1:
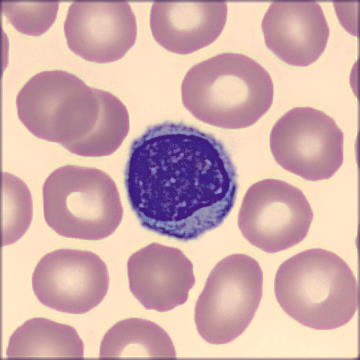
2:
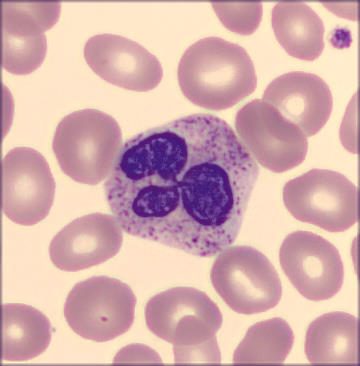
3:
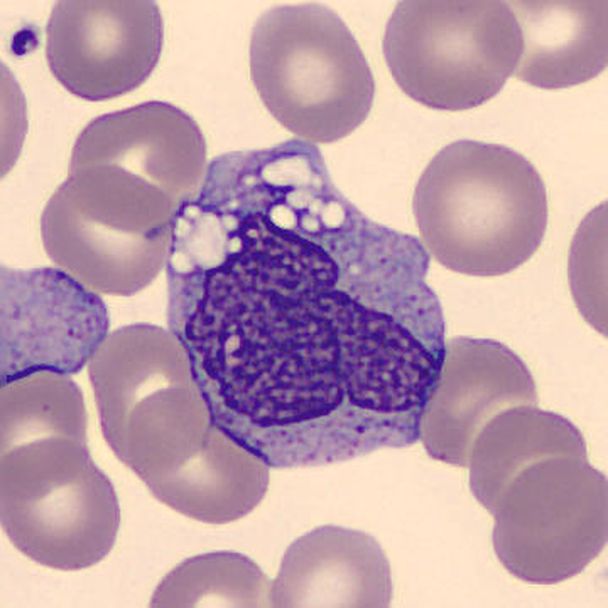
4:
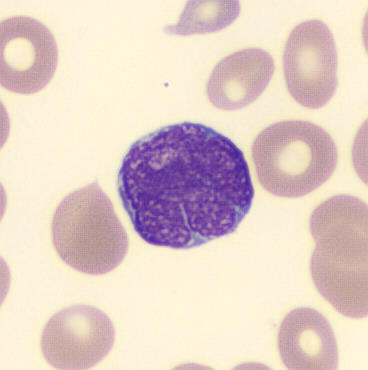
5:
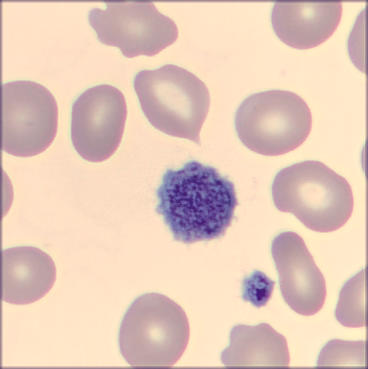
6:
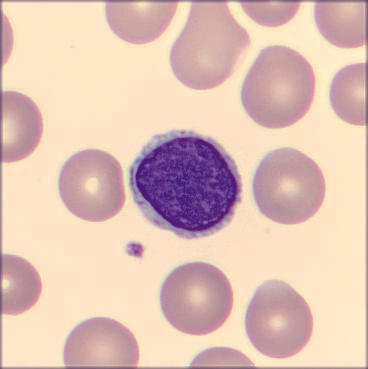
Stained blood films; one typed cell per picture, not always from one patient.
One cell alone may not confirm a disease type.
1: large granular lymphocyte
2: neutrophil
3: monocyte
4: mantle cell lymphoma cell
5: giant platelet
6: lymphocyte